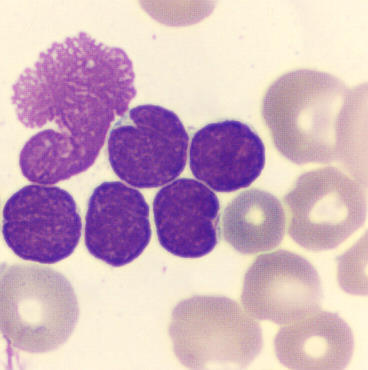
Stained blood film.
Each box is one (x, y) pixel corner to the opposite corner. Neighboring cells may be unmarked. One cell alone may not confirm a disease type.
(2, 182) to (82, 264): follicular lymphoma cell
(8, 34) to (115, 171): lysed cell
(83, 179) to (150, 267): follicular lymphoma cell
(105, 103) to (189, 187): follicular lymphoma cell
(151, 179) to (222, 258): follicular lymphoma cell
(188, 118) to (265, 191): follicular lymphoma cell
6 cells are marked: follicular lymphoma cell (5) and lysed cell (1).